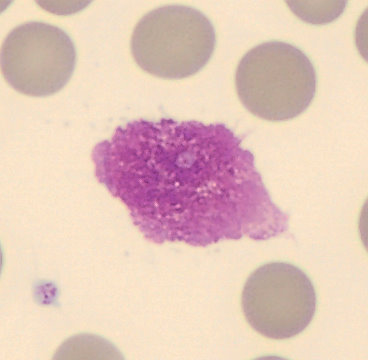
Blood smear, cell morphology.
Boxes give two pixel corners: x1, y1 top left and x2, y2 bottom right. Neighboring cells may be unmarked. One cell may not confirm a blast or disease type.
x1=90 y1=113 x2=289 y2=250: lysed cell